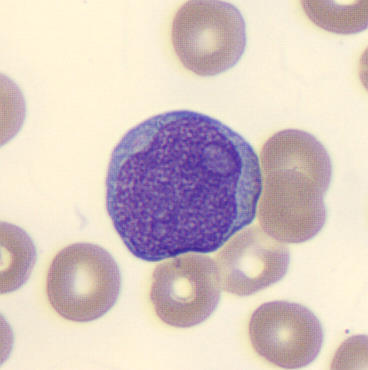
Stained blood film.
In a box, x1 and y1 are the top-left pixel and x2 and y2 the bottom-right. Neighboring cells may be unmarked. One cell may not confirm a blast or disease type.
Myeloblast: x1=101 y1=104 x2=262 y2=263